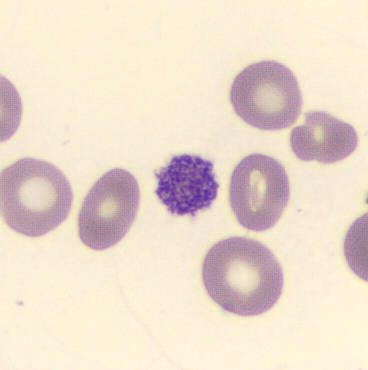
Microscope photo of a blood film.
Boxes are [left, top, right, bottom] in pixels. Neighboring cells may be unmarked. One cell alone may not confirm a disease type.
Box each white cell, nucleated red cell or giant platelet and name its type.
Giant platelet: [132, 145, 226, 220]